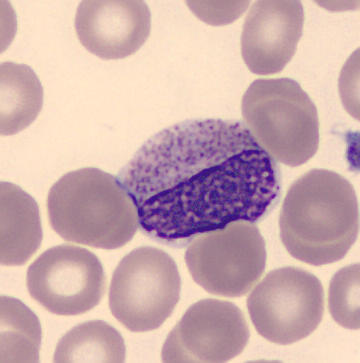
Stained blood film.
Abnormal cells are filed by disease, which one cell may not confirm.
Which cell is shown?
The cell is a metamyelocyte.